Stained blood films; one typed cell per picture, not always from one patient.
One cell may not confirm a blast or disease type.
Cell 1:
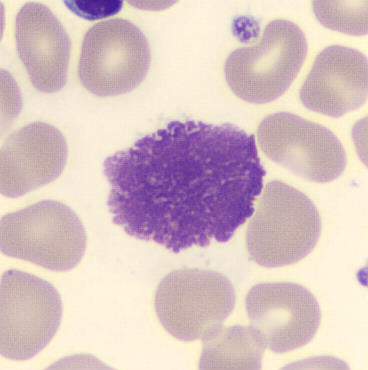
Lysed cell.
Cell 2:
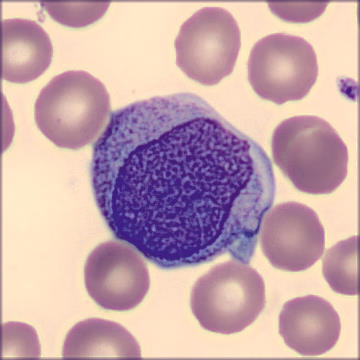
Acute promyelocytic leukemia (AML-M3) cell.